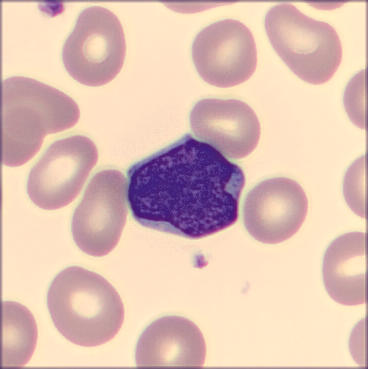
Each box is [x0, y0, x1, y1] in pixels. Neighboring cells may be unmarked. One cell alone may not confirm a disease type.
Microscope photo of a blood film.
Chronic lymphocytic leukemia cell: [125, 134, 245, 240]